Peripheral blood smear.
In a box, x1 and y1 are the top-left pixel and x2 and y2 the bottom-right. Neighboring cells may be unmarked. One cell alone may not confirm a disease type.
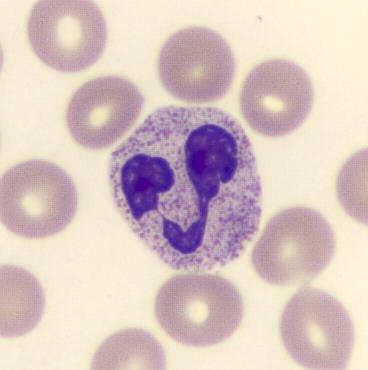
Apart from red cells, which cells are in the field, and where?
Neutrophil: x1=107 y1=103 x2=266 y2=274